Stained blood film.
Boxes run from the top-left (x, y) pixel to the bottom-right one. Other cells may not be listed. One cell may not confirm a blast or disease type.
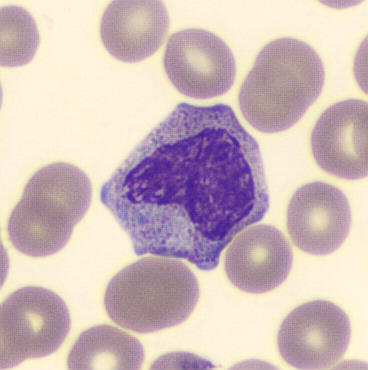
(98, 100) to (273, 272): metamyelocyte